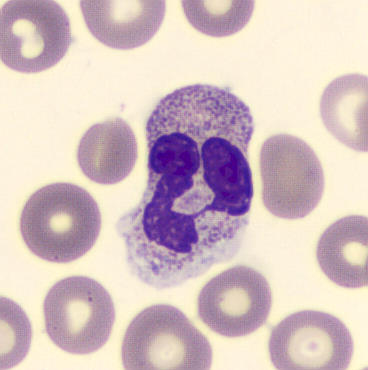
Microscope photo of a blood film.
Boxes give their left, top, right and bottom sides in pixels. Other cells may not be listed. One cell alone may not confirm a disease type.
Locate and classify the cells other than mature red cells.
Neutrophil: left=118, top=81, right=257, bottom=291